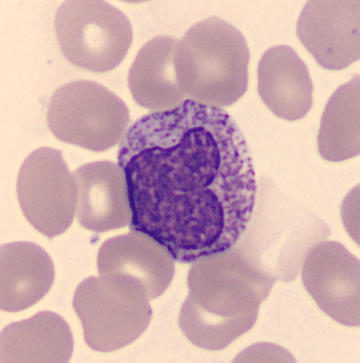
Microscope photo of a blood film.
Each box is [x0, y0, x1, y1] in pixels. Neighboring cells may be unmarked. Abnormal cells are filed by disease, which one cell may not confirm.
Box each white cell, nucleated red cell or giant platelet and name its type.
Metamyelocyte: [117, 98, 256, 264]